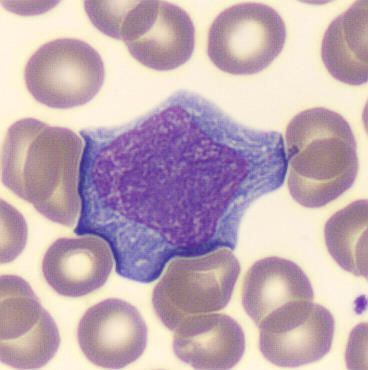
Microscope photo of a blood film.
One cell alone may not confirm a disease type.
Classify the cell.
Hyperbasophilic/activated lymphocyte.